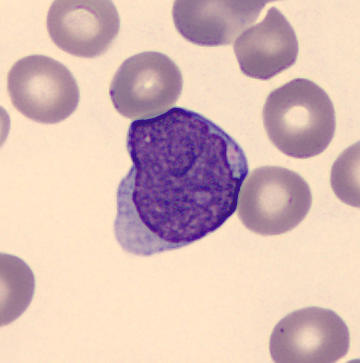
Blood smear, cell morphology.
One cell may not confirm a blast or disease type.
Lymphoblast.